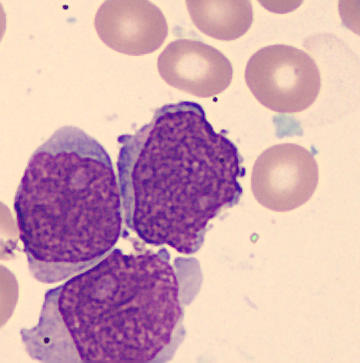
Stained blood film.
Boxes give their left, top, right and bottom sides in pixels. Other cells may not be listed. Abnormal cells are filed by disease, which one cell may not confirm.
3 cells are marked: lymphoblast (3).
Lymphoblast: left=10, top=126, right=125, bottom=283
Lymphoblast: left=19, top=245, right=187, bottom=363
Lymphoblast: left=114, top=98, right=243, bottom=254